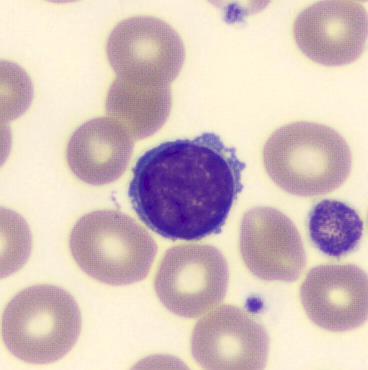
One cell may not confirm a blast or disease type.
Microscope photo of a blood film.
Classified as a lymphocyte.